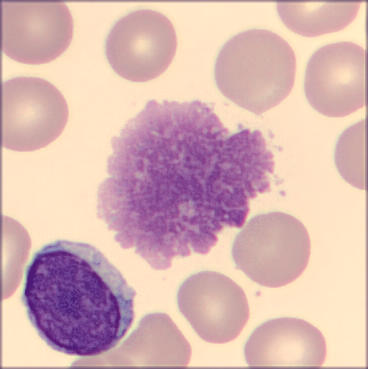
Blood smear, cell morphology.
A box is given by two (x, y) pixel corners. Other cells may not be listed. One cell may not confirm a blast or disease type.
Marginal zone lymphoma cell: (25, 230)-(117, 365)
Lysed cell: (97, 98)-(269, 267)